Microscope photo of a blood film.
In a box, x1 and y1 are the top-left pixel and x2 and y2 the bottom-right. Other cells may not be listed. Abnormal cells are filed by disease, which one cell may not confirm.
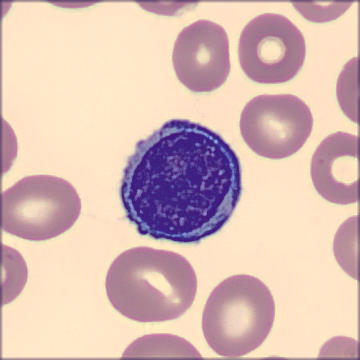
x1=118 y1=117 x2=244 y2=243: mantle cell lymphoma cell